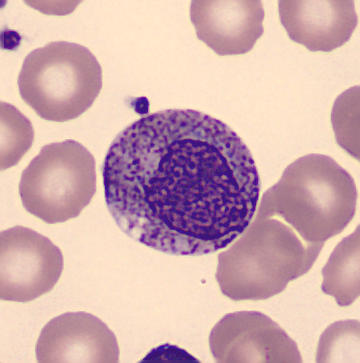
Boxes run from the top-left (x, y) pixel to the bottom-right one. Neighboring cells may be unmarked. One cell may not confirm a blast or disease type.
Blood smear, cell morphology.
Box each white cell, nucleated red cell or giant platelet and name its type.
Myelocyte: (101, 104) to (260, 255)